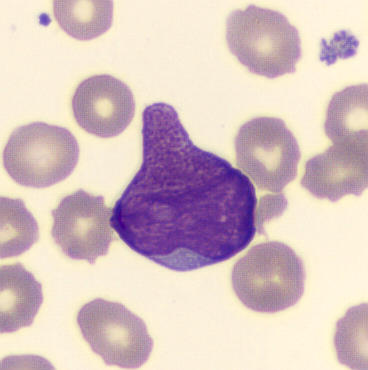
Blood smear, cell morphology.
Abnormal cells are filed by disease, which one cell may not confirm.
The cell is an acute promyelocytic leukemia (AML-M3) cell.